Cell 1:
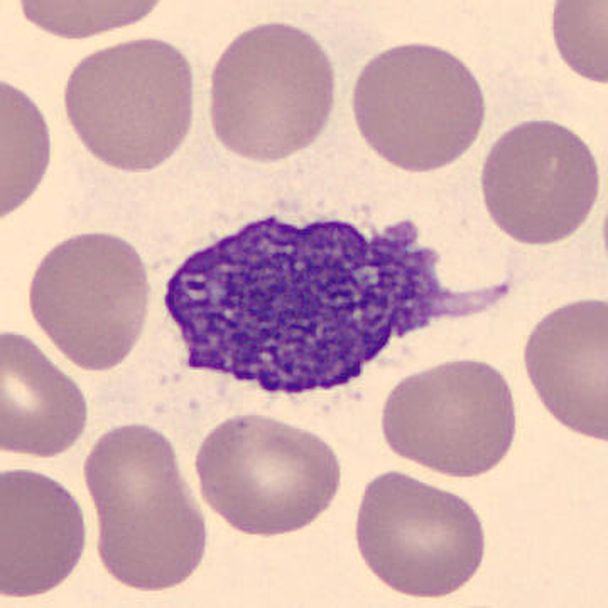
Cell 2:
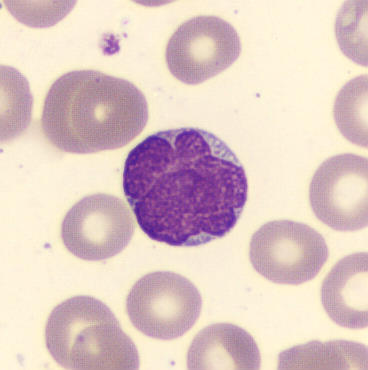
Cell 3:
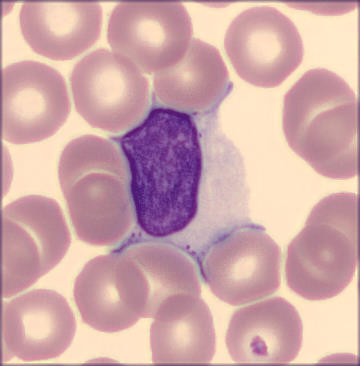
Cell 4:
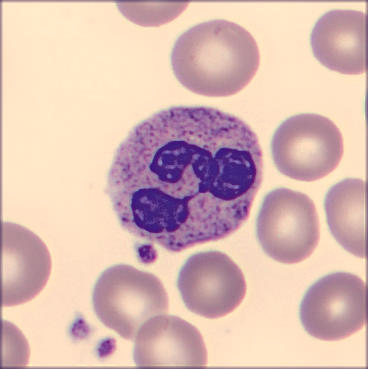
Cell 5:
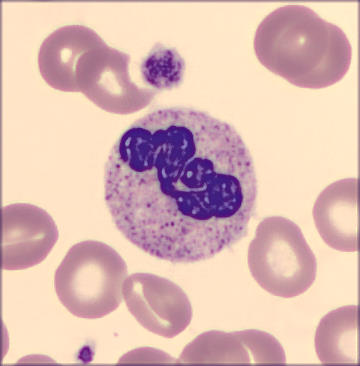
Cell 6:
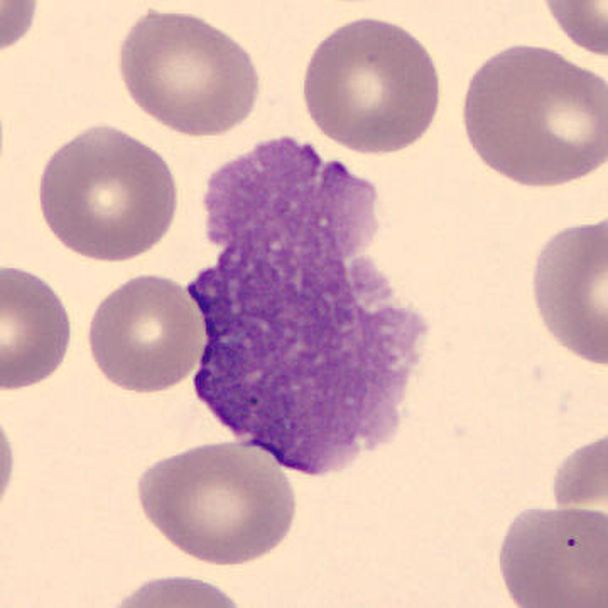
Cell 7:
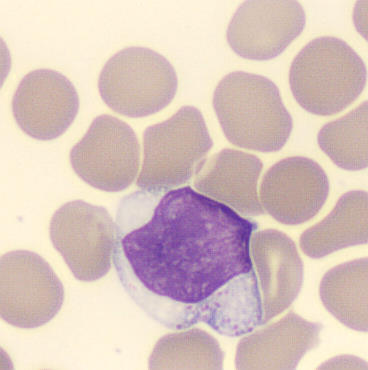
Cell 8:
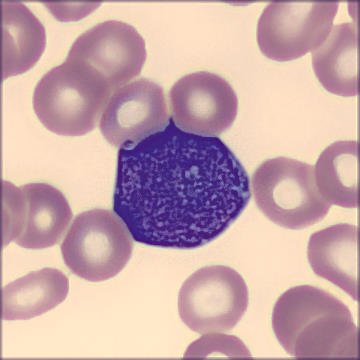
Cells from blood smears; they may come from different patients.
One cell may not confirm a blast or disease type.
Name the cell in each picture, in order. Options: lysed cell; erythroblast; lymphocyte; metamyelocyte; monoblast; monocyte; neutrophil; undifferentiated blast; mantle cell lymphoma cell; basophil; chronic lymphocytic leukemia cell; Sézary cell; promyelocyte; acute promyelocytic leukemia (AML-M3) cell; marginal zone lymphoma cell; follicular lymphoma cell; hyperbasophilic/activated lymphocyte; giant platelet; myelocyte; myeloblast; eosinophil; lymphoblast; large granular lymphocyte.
Cell 1: lysed cell
Cell 2: mantle cell lymphoma cell
Cell 3: hyperbasophilic/activated lymphocyte
Cell 4: neutrophil
Cell 5: neutrophil
Cell 6: lysed cell
Cell 7: large granular lymphocyte
Cell 8: undifferentiated blast